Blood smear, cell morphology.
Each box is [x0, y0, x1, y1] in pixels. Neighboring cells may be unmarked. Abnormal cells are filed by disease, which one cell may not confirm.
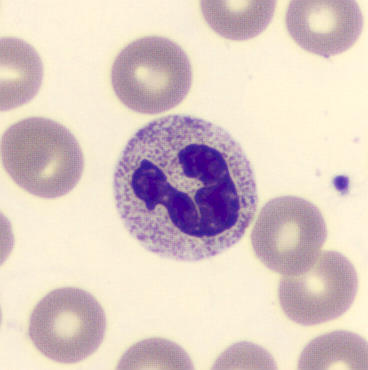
Neutrophil: [111, 112, 260, 265]